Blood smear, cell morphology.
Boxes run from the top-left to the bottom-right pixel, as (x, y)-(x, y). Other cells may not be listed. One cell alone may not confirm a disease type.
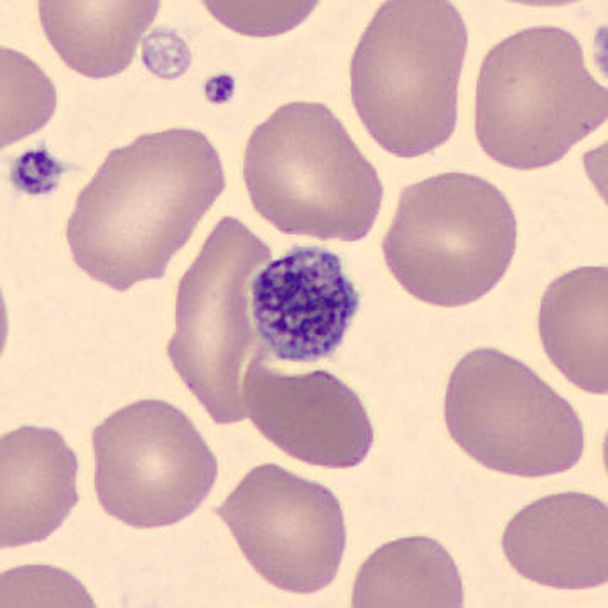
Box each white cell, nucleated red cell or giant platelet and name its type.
Giant platelet: (250, 242)-(362, 363)